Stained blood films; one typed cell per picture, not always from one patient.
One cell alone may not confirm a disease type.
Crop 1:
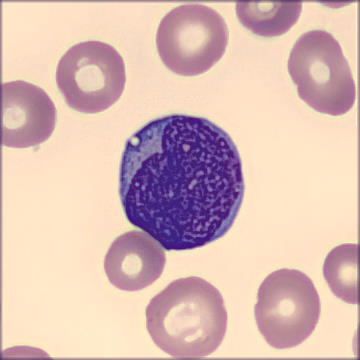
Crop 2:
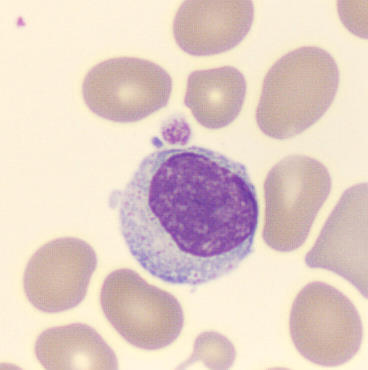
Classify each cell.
Crop 1: undifferentiated blast
Crop 2: large granular lymphocyte